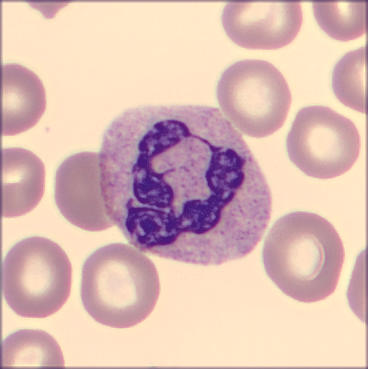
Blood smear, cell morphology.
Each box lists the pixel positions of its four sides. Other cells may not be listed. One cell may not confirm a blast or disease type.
Neutrophil: left=95, top=102, right=273, bottom=268